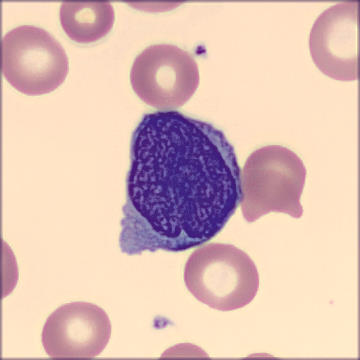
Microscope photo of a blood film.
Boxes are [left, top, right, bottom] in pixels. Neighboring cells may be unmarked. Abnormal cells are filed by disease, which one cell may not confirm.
[120, 110, 243, 254]: acute promyelocytic leukemia (AML-M3) cell